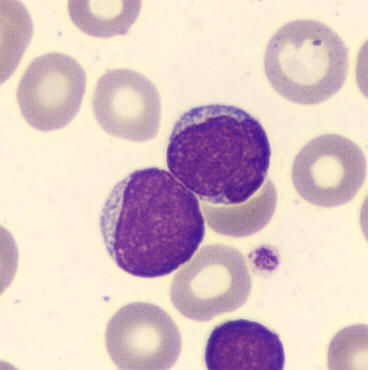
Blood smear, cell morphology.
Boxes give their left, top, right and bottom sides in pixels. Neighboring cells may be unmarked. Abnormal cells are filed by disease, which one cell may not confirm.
left=99, top=165, right=204, bottom=279: mantle cell lymphoma cell
left=165, top=100, right=273, bottom=208: mantle cell lymphoma cell